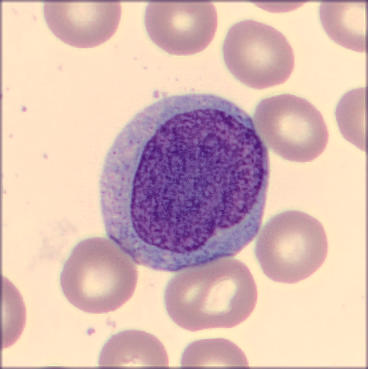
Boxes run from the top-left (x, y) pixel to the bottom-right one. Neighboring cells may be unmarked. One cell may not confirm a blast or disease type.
Peripheral blood smear.
Monoblast: (98, 90) to (271, 274)